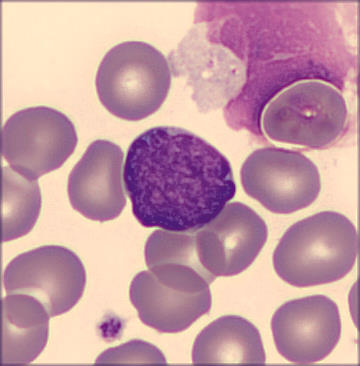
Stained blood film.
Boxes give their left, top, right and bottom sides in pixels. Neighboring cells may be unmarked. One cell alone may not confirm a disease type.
left=121, top=124, right=236, bottom=231: follicular lymphoma cell
left=195, top=0, right=337, bottom=139: lysed cell